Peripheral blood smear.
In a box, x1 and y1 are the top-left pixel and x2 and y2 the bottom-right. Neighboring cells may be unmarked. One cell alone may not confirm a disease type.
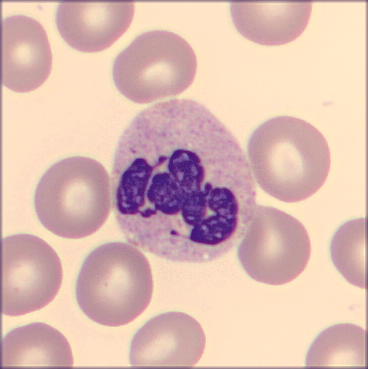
Neutrophil: x1=110 y1=98 x2=255 y2=265